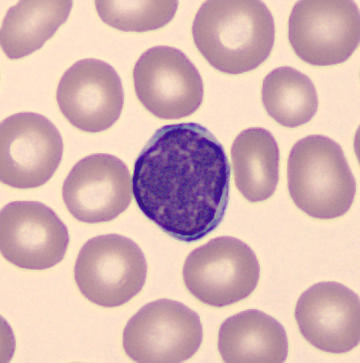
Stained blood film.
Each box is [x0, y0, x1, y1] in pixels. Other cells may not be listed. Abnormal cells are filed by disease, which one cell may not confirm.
[130, 120, 232, 244]: chronic lymphocytic leukemia cell